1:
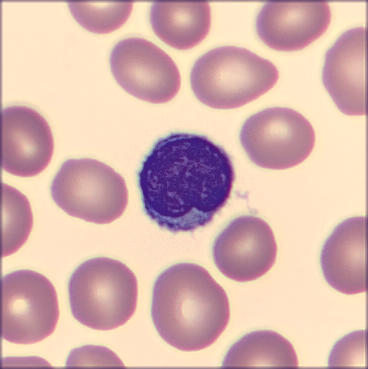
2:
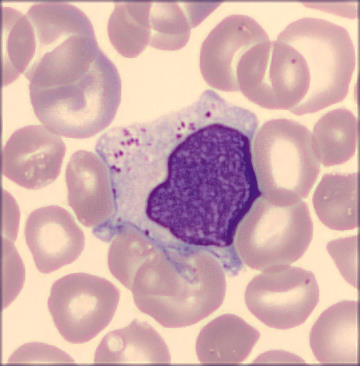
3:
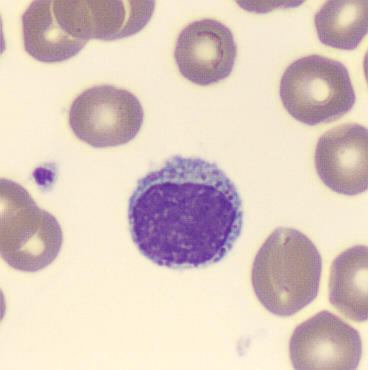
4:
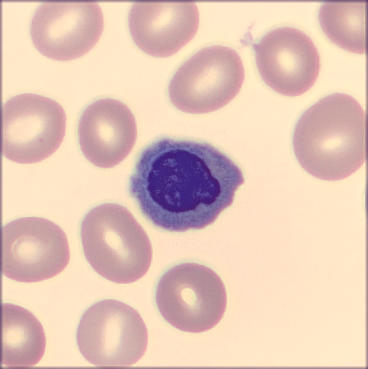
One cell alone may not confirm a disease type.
Stained blood films; one typed cell per picture, not always from one patient.
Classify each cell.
1: lymphocyte
2: large granular lymphocyte
3: large granular lymphocyte
4: erythroblast